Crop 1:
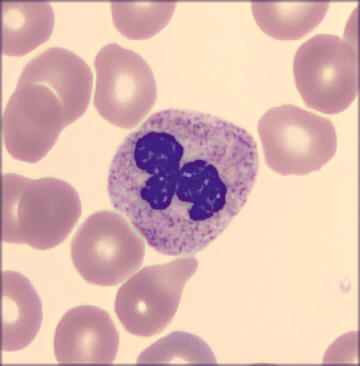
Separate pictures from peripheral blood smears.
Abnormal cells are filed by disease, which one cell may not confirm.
Neutrophil.
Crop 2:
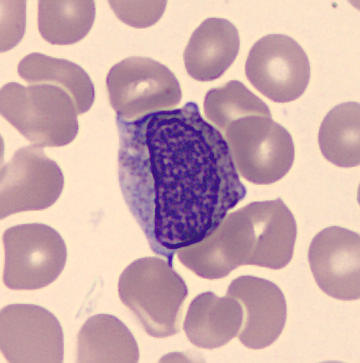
Myelocyte.
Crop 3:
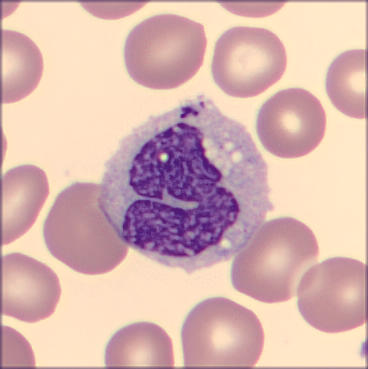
Monocyte.